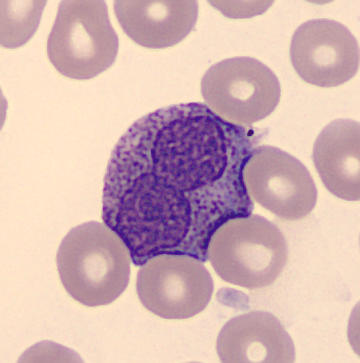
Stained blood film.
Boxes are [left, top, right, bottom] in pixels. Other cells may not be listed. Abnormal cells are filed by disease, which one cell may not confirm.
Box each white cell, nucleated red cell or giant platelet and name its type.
Metamyelocyte: [98, 100, 256, 270]